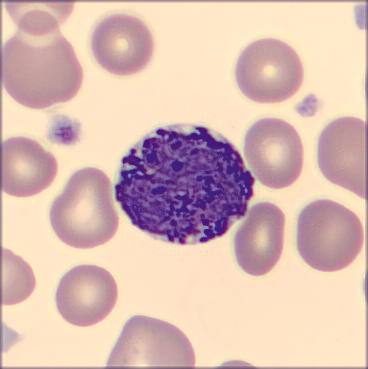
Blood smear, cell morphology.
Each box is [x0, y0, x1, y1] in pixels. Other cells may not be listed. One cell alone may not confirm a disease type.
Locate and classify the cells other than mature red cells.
Basophil: [114, 119, 252, 248]